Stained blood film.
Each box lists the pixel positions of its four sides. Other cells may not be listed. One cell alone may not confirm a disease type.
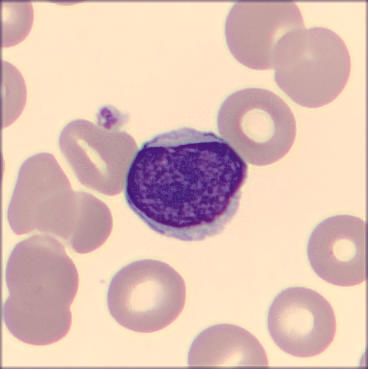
left=124, top=124, right=247, bottom=242: chronic lymphocytic leukemia cell